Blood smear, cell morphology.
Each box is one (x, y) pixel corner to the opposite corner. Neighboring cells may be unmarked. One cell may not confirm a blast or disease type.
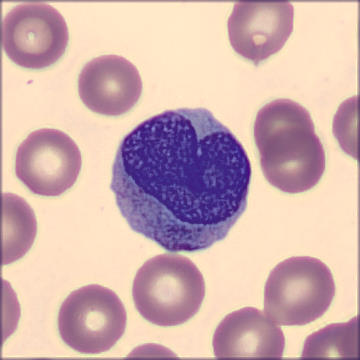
(110, 104) to (253, 253): acute promyelocytic leukemia (AML-M3) cell